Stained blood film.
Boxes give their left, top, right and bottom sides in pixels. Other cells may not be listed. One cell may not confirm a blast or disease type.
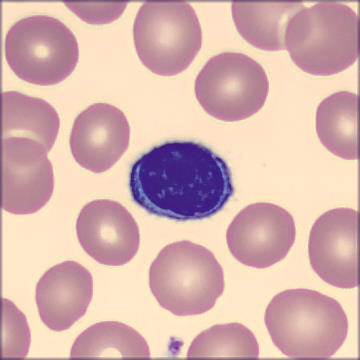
Chronic lymphocytic leukemia cell: left=127, top=136, right=236, bottom=222